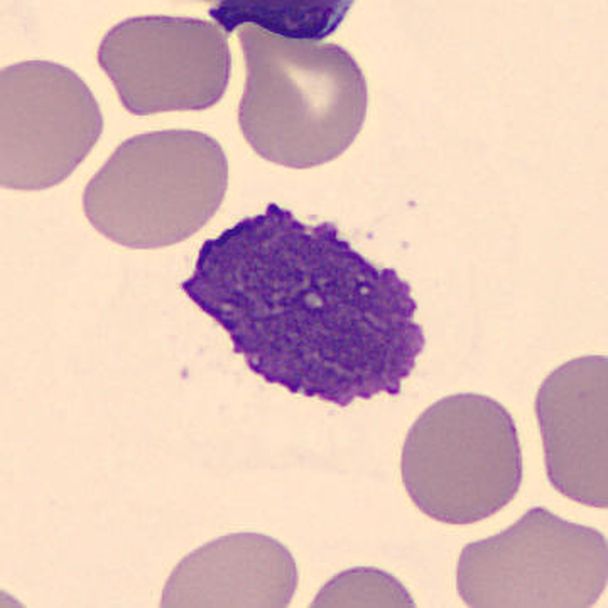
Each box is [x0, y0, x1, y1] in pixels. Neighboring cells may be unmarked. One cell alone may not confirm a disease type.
Stained blood film.
Lysed cell: [179, 201, 423, 408]